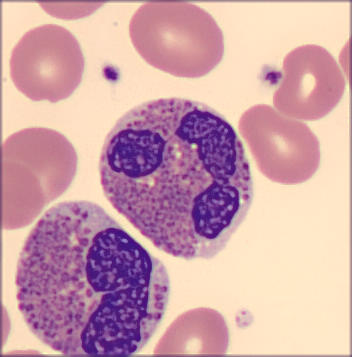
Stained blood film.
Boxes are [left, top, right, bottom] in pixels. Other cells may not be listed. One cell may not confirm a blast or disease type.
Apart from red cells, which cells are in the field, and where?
Eosinophil: [12, 200, 170, 357]
Eosinophil: [98, 94, 253, 261]